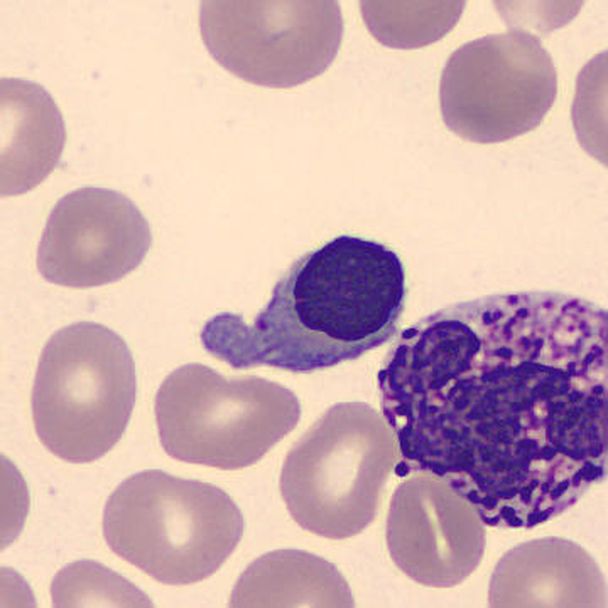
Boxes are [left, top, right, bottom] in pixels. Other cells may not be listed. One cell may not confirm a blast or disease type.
Blood smear, cell morphology.
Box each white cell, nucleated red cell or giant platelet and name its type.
Erythroblast: [254, 229, 405, 372]
Basophil: [377, 285, 608, 535]